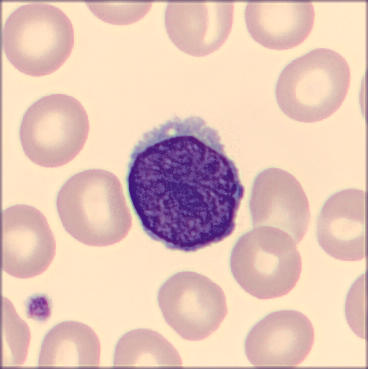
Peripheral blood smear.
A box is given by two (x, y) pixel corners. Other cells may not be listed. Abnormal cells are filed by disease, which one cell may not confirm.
Sézary cell: (124, 115)-(244, 251)